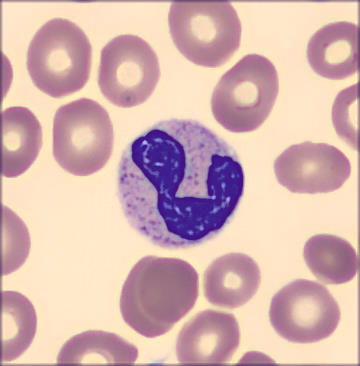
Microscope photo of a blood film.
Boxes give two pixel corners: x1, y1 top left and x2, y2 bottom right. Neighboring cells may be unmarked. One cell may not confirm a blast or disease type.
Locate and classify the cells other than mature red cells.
Neutrophil: x1=115 y1=116 x2=246 y2=252